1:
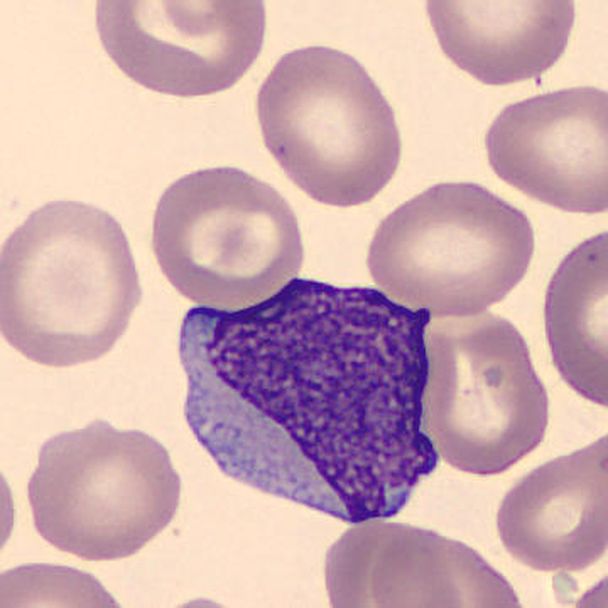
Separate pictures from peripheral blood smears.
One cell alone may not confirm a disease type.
Myeloblast.
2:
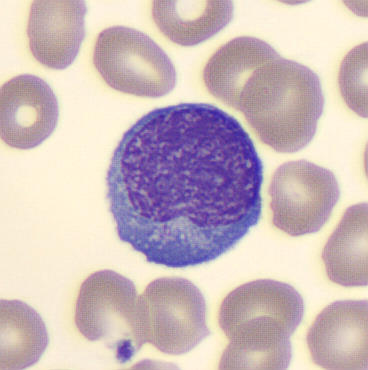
Hyperbasophilic/activated lymphocyte.
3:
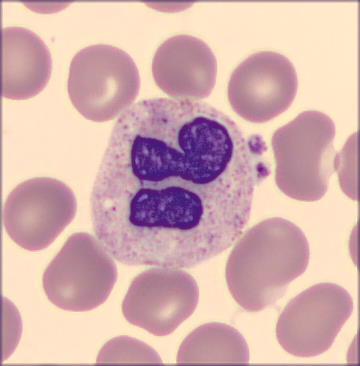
Neutrophil.